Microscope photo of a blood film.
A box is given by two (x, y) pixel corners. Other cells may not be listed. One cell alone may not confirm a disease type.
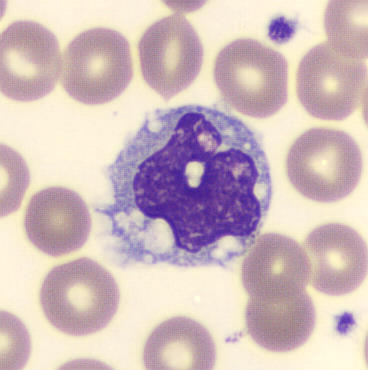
Monocyte: (91, 101)-(276, 271)